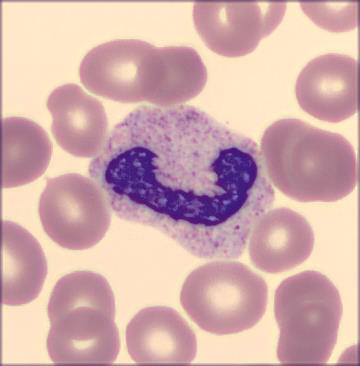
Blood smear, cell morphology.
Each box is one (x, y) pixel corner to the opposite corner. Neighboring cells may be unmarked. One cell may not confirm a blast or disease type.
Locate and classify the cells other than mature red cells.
Neutrophil: (91, 102) to (273, 259)